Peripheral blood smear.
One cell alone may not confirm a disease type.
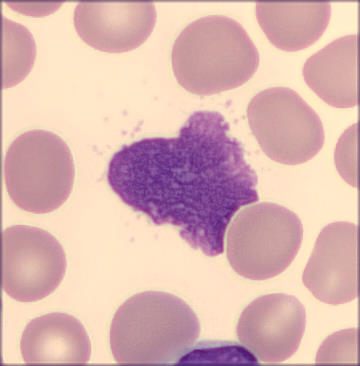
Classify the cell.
This is a lysed cell.